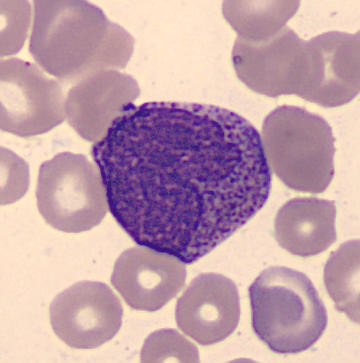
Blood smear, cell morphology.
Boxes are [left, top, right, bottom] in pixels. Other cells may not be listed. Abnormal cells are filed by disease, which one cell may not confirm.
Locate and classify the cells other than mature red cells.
Promyelocyte: [91, 96, 273, 265]